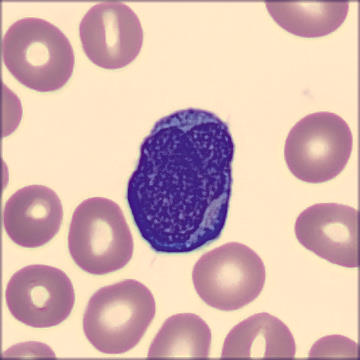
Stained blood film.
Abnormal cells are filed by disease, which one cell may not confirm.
Acute promyelocytic leukemia (AML-M3) cell.